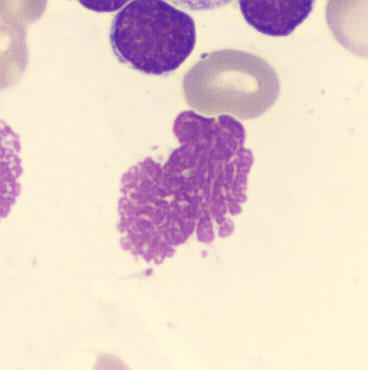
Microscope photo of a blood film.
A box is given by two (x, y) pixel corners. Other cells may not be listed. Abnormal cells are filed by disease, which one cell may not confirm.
Lysed cell: (113, 115)-(256, 282)